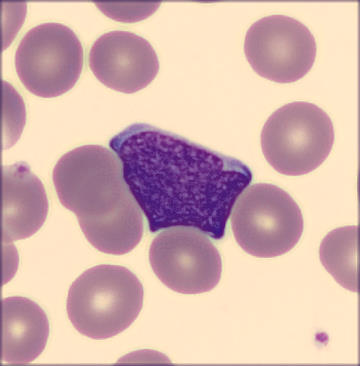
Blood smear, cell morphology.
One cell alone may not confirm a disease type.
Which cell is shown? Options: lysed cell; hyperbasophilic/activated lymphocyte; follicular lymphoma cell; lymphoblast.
Follicular lymphoma cell.